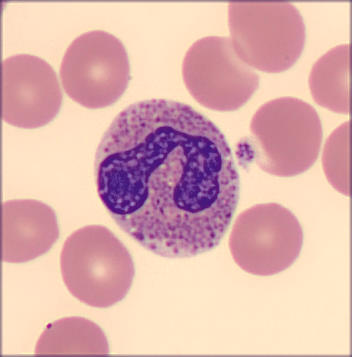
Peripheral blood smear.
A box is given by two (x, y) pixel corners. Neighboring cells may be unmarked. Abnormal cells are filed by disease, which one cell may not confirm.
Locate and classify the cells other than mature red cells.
Eosinophil: (92, 97)-(241, 261)